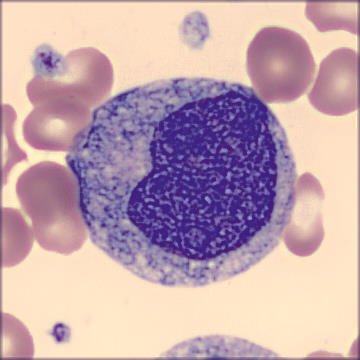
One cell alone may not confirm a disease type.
Microscope photo of a blood film.
Promyelocyte.